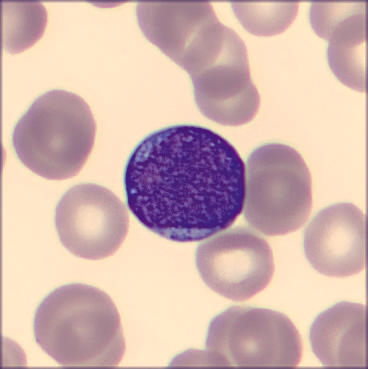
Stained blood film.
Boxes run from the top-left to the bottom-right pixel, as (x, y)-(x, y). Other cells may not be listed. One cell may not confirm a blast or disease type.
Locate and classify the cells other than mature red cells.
Lymphoblast: (123, 122)-(246, 245)